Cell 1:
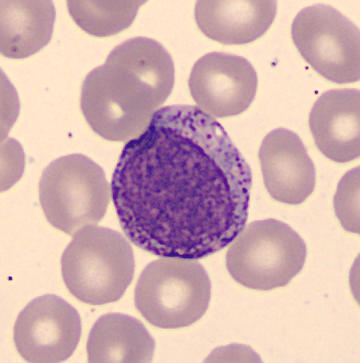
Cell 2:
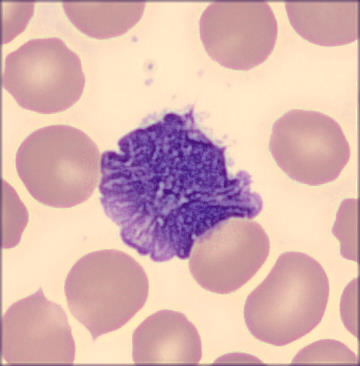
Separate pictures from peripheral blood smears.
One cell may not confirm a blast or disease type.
Cell 1: myelocyte
Cell 2: lysed cell